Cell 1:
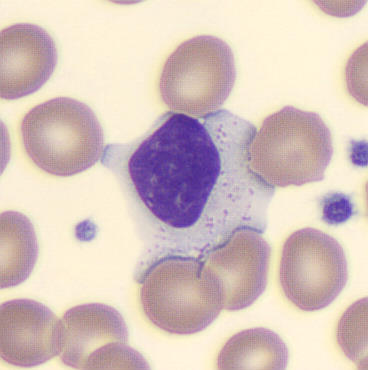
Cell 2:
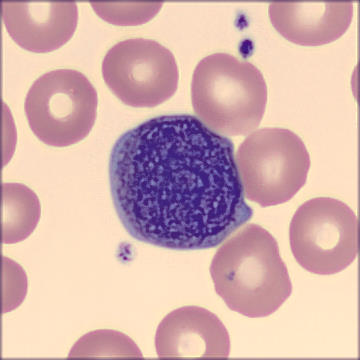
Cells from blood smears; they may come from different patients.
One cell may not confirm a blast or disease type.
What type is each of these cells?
Cell 1: large granular lymphocyte
Cell 2: myeloblast